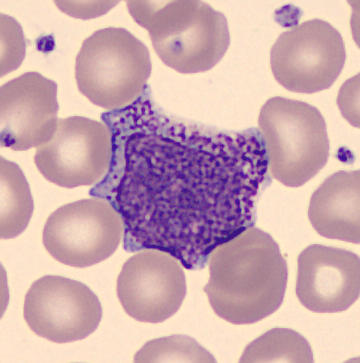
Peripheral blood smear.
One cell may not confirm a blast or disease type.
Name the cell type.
Promyelocyte.